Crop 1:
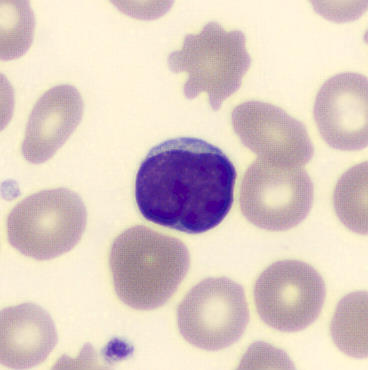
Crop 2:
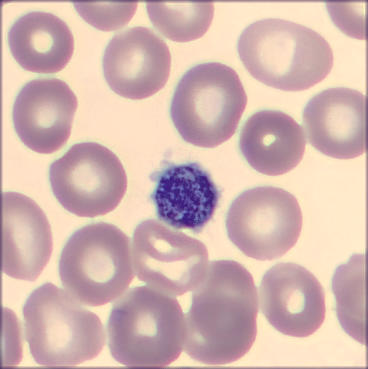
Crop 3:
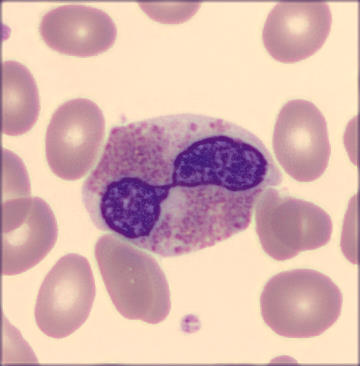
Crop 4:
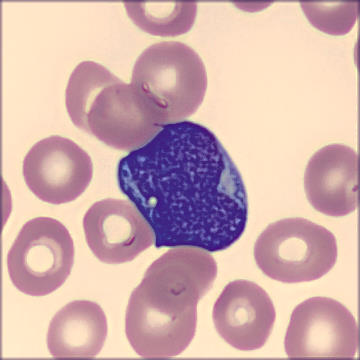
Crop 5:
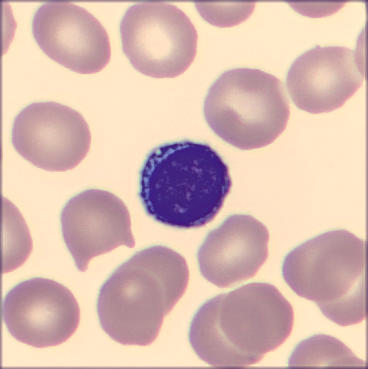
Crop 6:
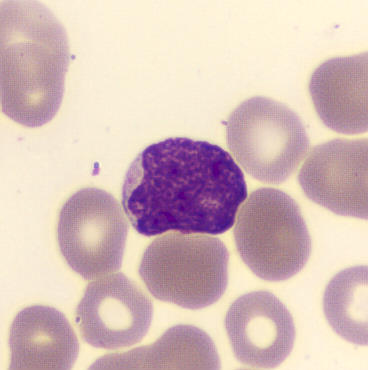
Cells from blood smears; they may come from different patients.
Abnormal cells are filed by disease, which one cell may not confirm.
Crop 1: chronic lymphocytic leukemia cell
Crop 2: giant platelet
Crop 3: eosinophil
Crop 4: undifferentiated blast
Crop 5: lymphocyte
Crop 6: myeloblast